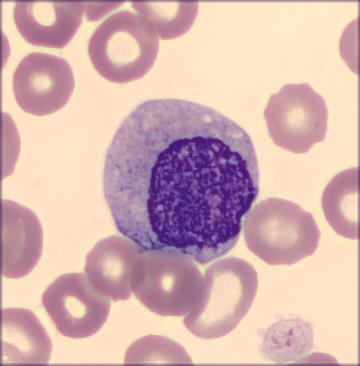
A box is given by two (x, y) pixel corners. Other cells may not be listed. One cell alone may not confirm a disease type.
Microscope photo of a blood film.
Myelocyte: (101, 97)-(261, 265)